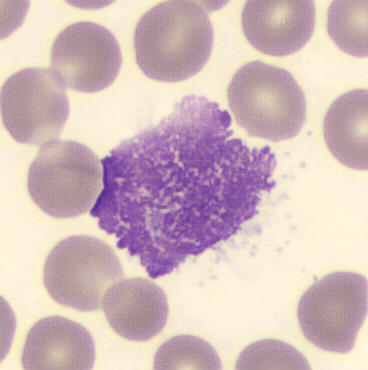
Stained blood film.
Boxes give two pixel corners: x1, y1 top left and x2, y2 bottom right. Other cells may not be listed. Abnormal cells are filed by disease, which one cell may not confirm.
Lysed cell: x1=88 y1=95 x2=281 y2=280